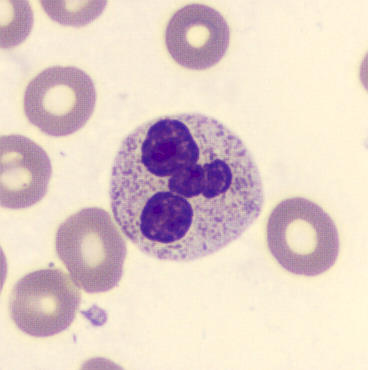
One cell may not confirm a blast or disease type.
Stained blood film.
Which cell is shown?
Neutrophil.